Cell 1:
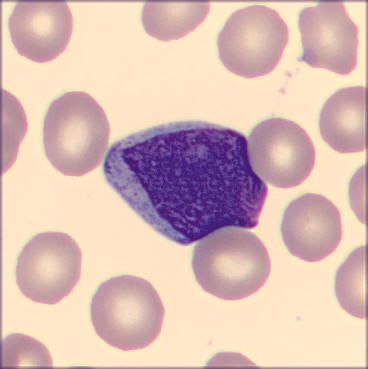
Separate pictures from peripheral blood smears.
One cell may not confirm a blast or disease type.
Lymphoblast.
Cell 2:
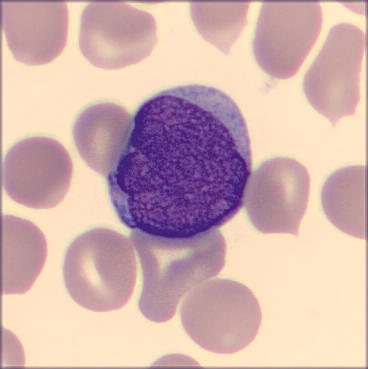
Myeloblast.
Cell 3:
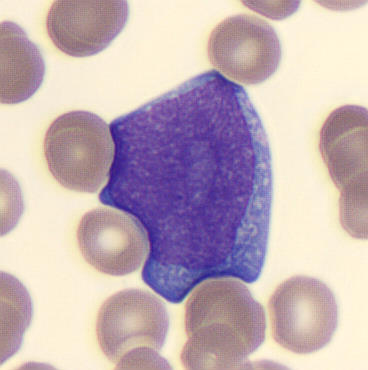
Undifferentiated blast.
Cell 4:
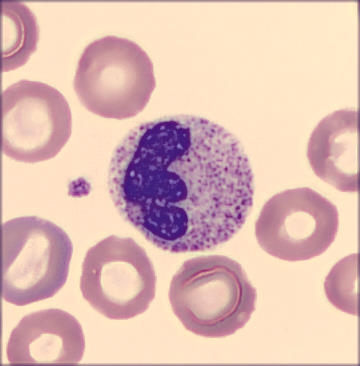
Neutrophil.
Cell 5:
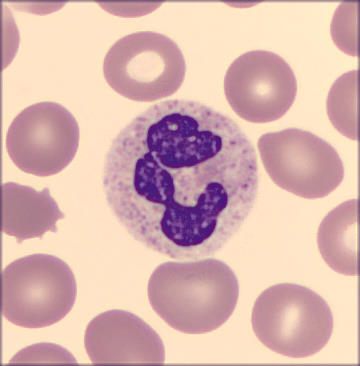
Neutrophil.
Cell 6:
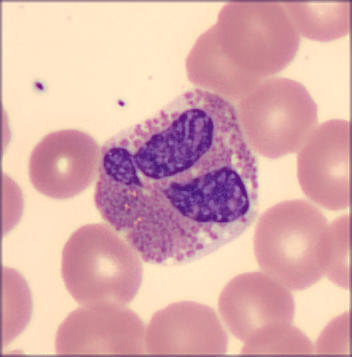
Eosinophil.
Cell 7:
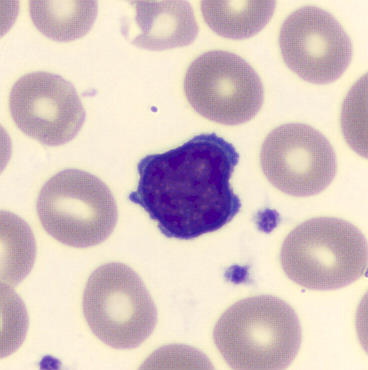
Lymphocyte.
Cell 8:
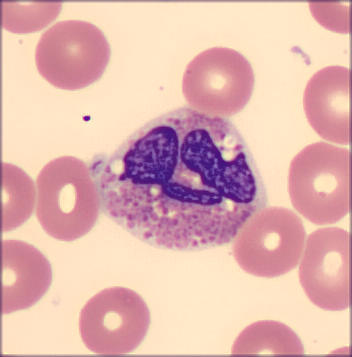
Eosinophil.